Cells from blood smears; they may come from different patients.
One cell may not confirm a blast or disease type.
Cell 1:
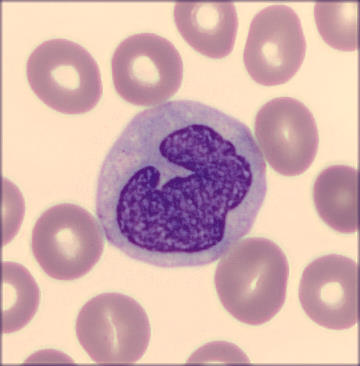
Monocyte.
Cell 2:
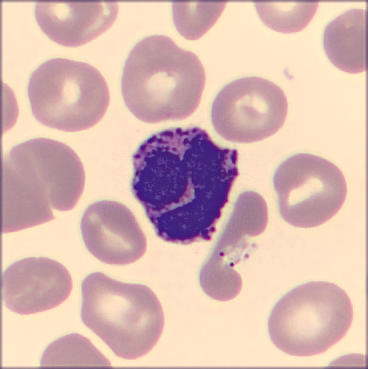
Basophil.
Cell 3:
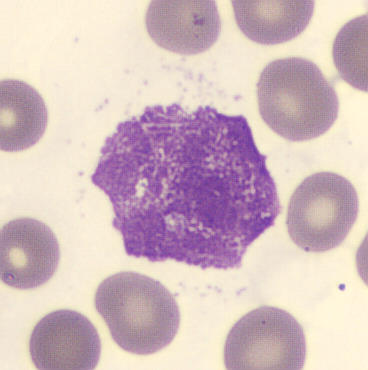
Lysed cell.
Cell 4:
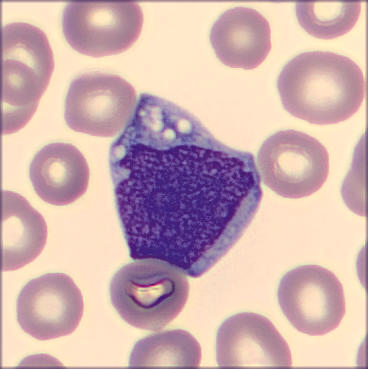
Myeloblast.
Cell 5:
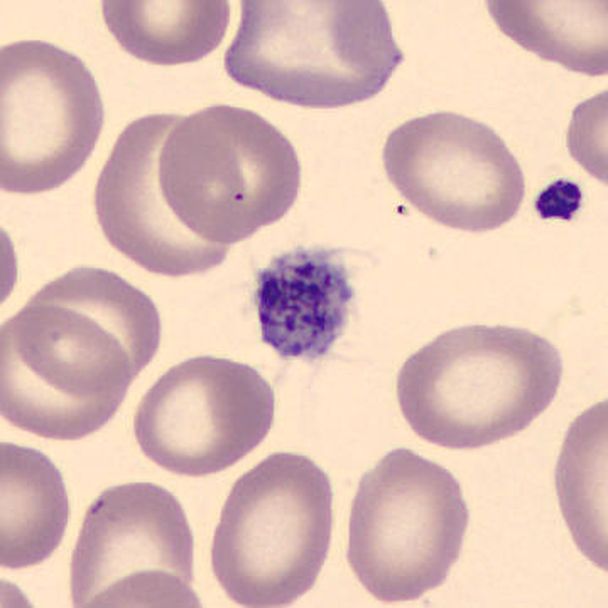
Giant platelet.
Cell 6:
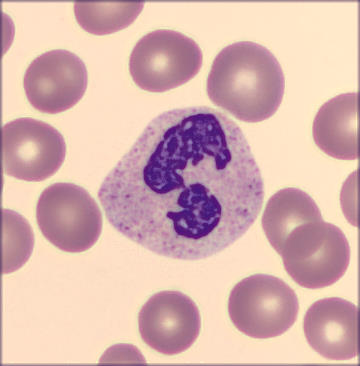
Neutrophil.